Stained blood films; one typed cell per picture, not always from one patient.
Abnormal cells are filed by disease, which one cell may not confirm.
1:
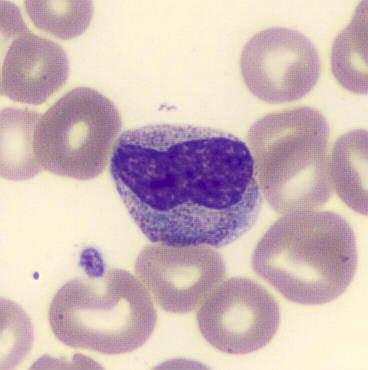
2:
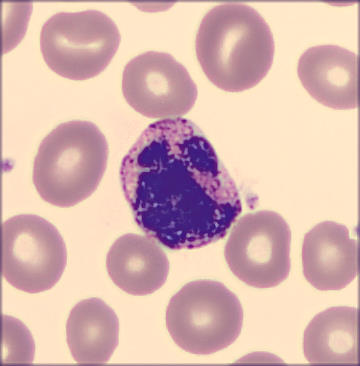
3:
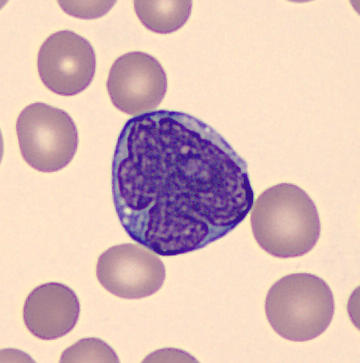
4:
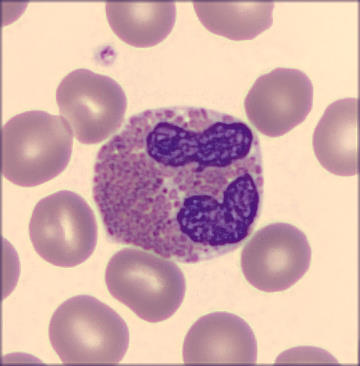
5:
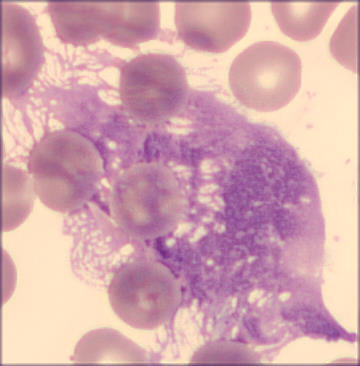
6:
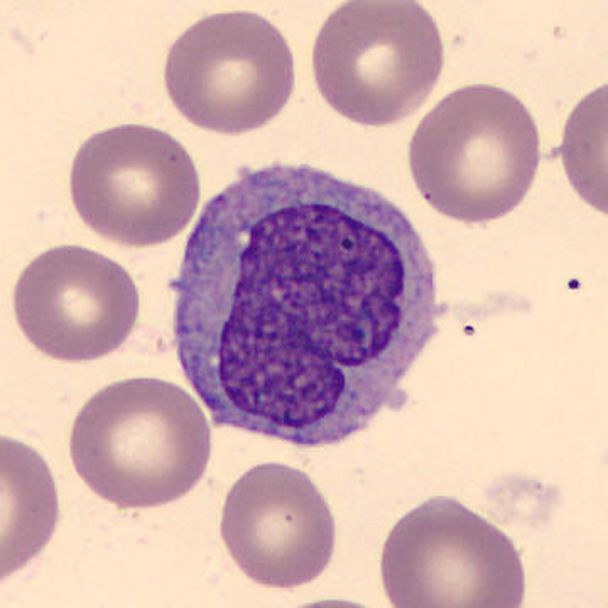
1: metamyelocyte
2: basophil
3: lymphoblast
4: eosinophil
5: lysed cell
6: monocyte